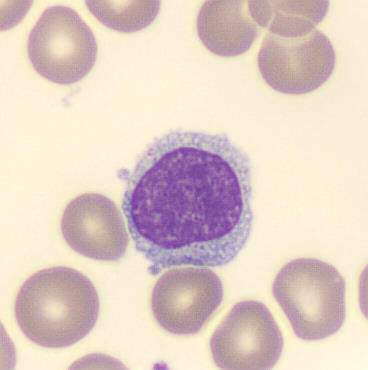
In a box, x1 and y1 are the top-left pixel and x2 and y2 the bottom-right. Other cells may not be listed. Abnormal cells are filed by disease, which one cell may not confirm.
Blood smear, cell morphology.
x1=120 y1=125 x2=258 y2=273: large granular lymphocyte